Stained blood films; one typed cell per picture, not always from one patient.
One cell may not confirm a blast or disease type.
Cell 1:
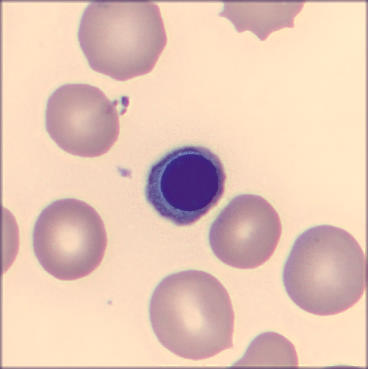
Erythroblast.
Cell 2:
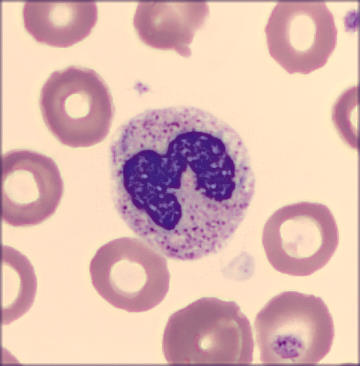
Neutrophil.
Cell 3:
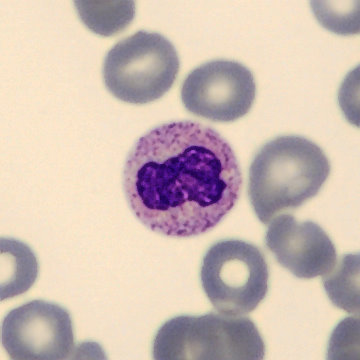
Neutrophil.
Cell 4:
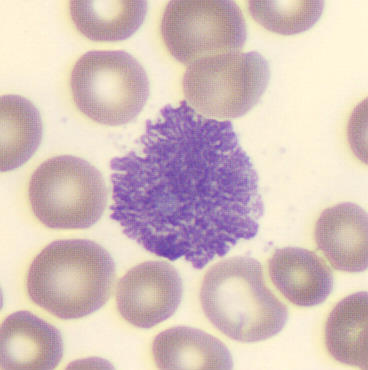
Lysed cell.
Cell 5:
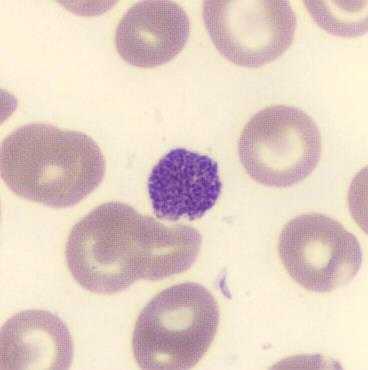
Giant platelet.
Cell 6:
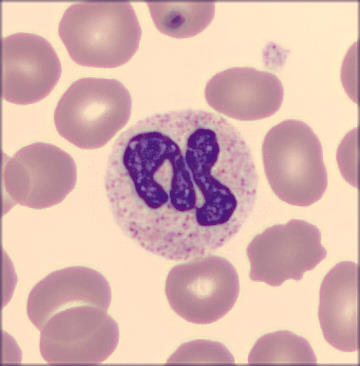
Neutrophil.